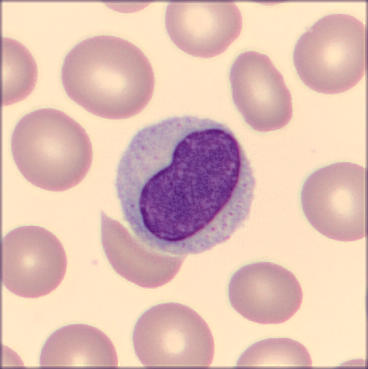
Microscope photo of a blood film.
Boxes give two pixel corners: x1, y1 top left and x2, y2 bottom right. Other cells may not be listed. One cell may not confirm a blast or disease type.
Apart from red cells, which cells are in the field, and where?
Large granular lymphocyte: x1=113 y1=114 x2=255 y2=257